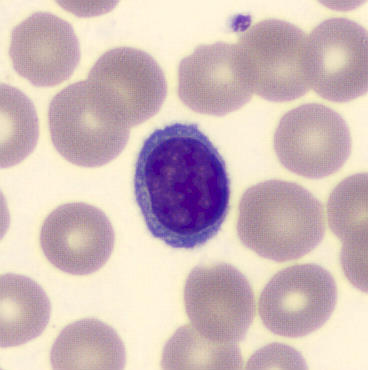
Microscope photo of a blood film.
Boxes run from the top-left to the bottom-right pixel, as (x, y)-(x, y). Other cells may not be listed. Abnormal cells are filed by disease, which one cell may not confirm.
Lymphocyte: (130, 120)-(233, 250)